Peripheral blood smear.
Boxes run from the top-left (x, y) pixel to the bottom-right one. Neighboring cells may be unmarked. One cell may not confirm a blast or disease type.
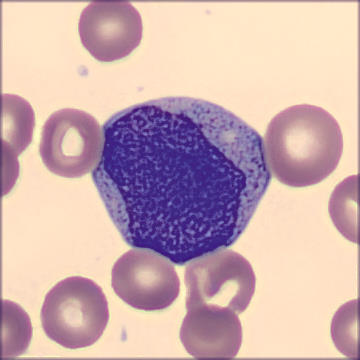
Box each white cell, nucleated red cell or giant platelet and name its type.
Acute promyelocytic leukemia (AML-M3) cell: (89, 94) to (273, 268)